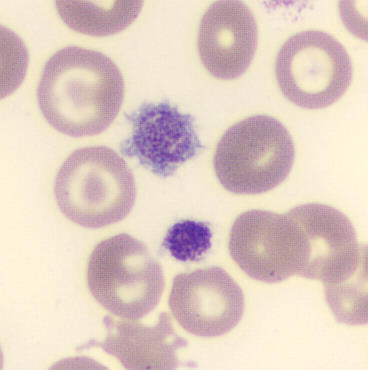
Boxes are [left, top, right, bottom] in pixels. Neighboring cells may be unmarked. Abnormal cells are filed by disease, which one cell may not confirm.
Microscope photo of a blood film.
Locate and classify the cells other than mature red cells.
Giant platelet: [120, 99, 205, 177]
Giant platelet: [147, 203, 222, 285]